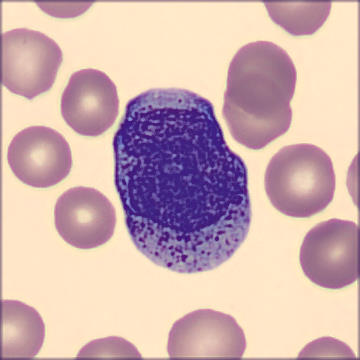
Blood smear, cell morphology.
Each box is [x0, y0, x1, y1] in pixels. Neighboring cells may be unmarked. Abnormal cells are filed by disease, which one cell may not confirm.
Acute promyelocytic leukemia (AML-M3) cell: [110, 85, 252, 277]